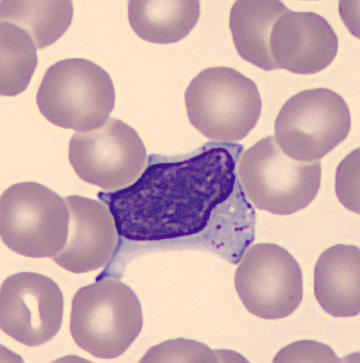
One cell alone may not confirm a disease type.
Microscope photo of a blood film.
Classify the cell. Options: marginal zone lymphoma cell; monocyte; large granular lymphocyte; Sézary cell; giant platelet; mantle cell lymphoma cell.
The cell is a large granular lymphocyte.